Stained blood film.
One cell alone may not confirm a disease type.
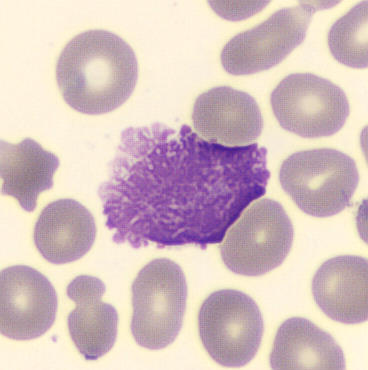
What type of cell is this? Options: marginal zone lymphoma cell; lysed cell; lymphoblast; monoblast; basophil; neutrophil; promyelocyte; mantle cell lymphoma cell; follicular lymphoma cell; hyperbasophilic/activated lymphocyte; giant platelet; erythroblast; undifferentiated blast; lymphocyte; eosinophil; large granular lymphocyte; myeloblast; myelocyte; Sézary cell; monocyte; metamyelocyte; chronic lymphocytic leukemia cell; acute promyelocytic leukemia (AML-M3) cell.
Lysed cell.